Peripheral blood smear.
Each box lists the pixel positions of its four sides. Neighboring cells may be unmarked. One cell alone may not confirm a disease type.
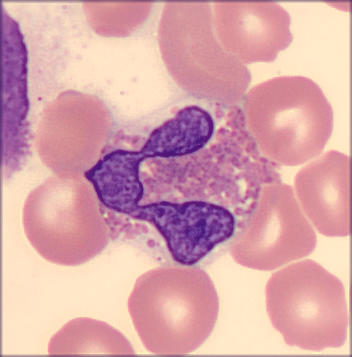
Eosinophil: left=85, top=99, right=278, bottom=268